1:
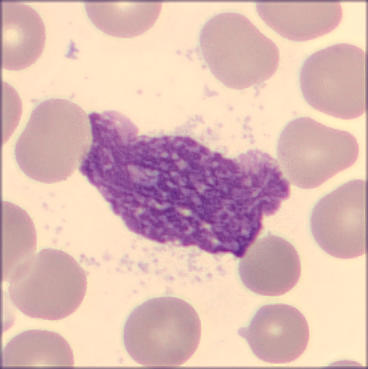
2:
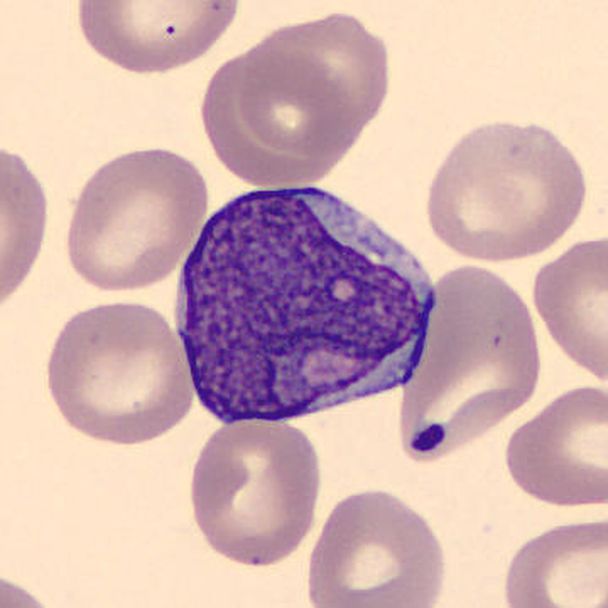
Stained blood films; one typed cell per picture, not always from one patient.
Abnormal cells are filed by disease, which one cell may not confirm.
1: lysed cell
2: myeloblast